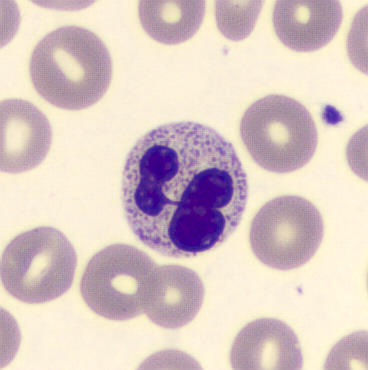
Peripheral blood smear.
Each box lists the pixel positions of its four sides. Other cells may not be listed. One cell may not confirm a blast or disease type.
Neutrophil: left=120, top=119, right=250, bottom=260